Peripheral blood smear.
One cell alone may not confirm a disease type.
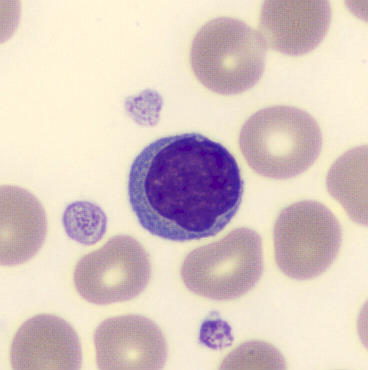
The cell is a lymphocyte.